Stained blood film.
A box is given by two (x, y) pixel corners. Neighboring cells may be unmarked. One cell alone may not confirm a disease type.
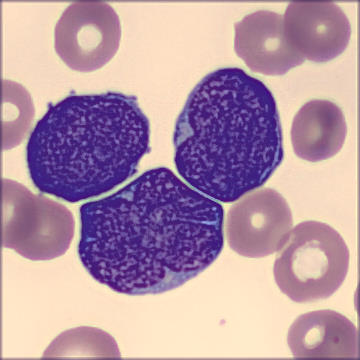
(26, 88)-(150, 205): undifferentiated blast
(76, 167)-(226, 297): undifferentiated blast
(172, 65)-(286, 205): undifferentiated blast
3 cells are marked: undifferentiated blast (3).